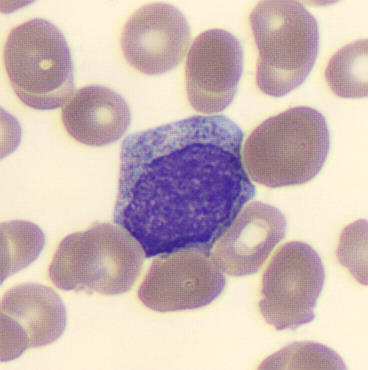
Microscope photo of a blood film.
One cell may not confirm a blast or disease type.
Myelocyte.